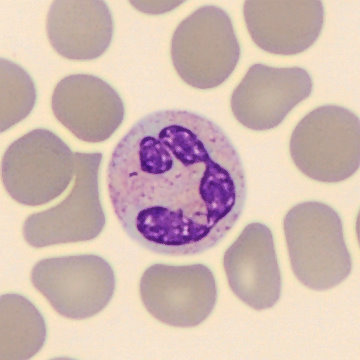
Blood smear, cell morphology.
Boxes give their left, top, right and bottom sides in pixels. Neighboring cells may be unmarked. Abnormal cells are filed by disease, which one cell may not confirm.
Neutrophil: left=102, top=106, right=248, bottom=257